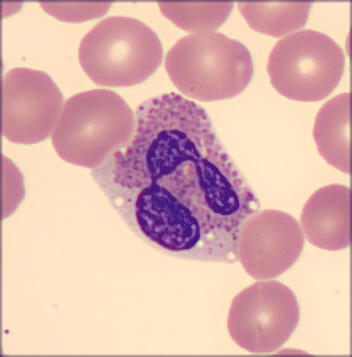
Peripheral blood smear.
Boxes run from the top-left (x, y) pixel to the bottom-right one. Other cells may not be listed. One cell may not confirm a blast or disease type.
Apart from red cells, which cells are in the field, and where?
Eosinophil: (92, 92) to (256, 266)